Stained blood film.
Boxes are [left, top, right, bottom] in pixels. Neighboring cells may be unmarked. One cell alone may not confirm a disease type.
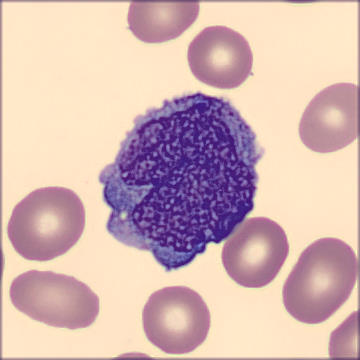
[98, 90, 263, 271]: acute promyelocytic leukemia (AML-M3) cell